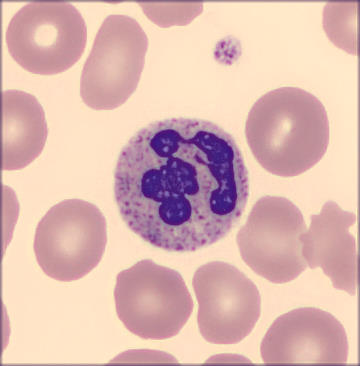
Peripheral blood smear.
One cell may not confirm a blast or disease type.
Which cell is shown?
Neutrophil.